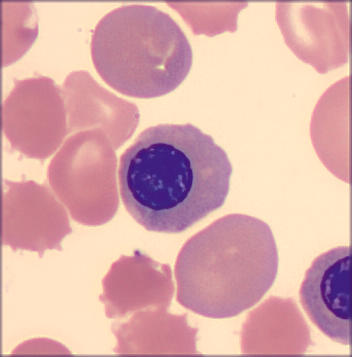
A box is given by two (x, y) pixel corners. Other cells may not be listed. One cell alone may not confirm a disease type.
Stained blood film.
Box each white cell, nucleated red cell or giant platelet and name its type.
Erythroblast: (120, 121)-(232, 234)
Erythroblast: (299, 246)-(351, 344)